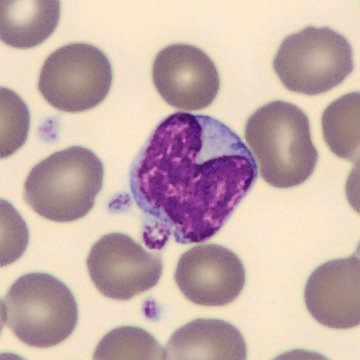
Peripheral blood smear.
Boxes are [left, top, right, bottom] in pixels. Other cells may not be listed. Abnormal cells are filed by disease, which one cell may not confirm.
[124, 107, 259, 249]: follicular lymphoma cell